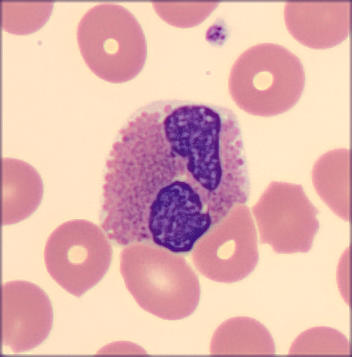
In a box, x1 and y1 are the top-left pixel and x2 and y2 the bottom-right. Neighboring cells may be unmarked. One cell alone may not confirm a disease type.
Blood smear, cell morphology.
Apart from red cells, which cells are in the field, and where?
Eosinophil: x1=98 y1=96 x2=249 y2=255